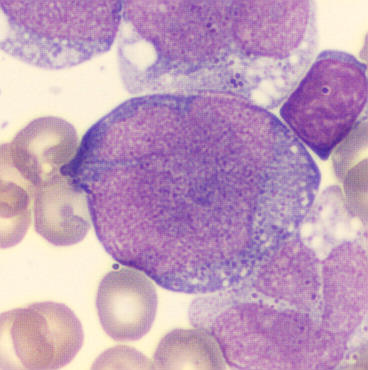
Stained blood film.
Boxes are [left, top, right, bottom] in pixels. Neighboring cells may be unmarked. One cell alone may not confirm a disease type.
Monoblast: [70, 83, 325, 302]